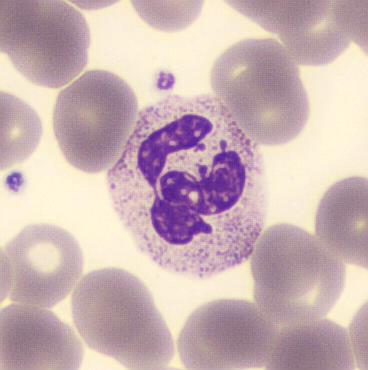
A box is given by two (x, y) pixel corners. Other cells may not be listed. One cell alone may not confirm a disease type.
Blood smear, cell morphology.
Neutrophil: (107, 90)-(267, 282)